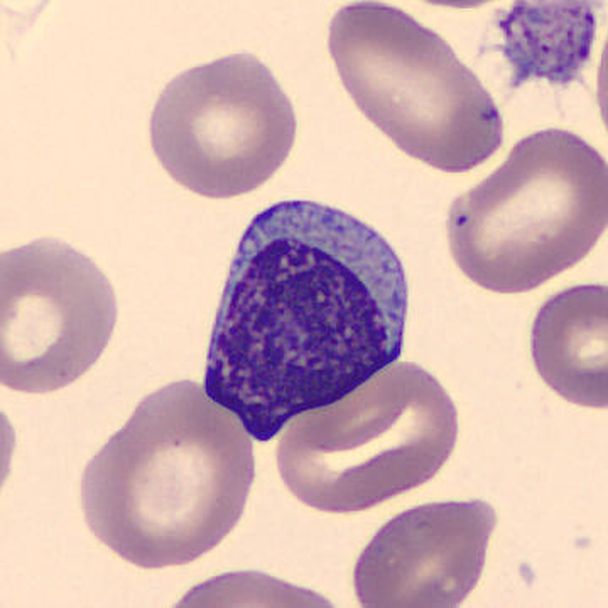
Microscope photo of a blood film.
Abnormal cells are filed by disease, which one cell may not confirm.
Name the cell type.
The cell is a lymphocyte.